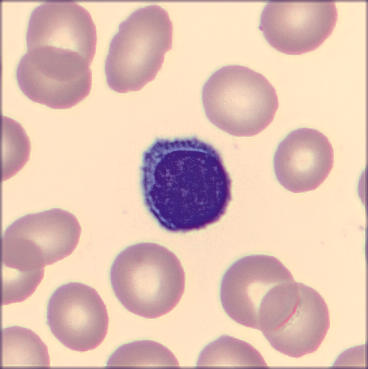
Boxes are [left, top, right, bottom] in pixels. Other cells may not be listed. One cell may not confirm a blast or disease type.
Peripheral blood smear.
Lymphocyte: [137, 134, 231, 233]